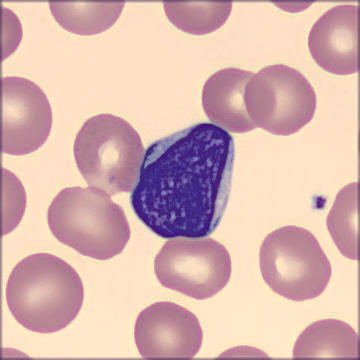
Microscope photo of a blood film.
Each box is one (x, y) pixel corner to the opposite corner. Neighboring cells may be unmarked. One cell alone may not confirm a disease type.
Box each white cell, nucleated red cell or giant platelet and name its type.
Chronic lymphocytic leukemia cell: (130, 119) to (237, 239)